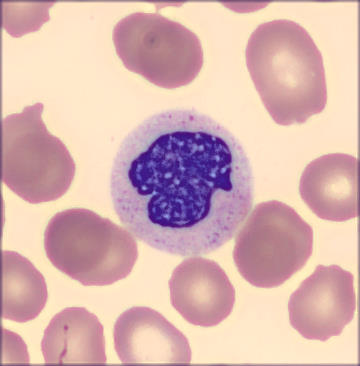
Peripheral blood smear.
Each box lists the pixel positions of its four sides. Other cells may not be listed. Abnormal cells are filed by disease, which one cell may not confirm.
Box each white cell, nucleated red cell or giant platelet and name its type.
Neutrophil: left=109, top=105, right=254, bottom=257